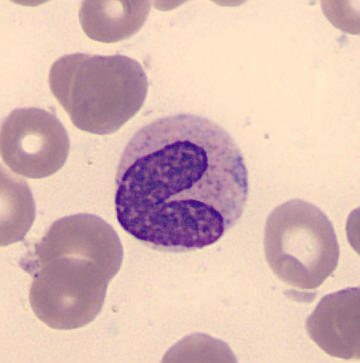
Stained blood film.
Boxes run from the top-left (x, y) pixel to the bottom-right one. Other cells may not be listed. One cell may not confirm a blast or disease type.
(111, 113) to (251, 256): metamyelocyte